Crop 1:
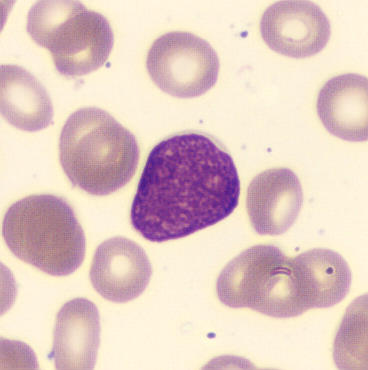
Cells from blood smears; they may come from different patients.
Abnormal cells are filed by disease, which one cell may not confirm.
Lymphoblast.
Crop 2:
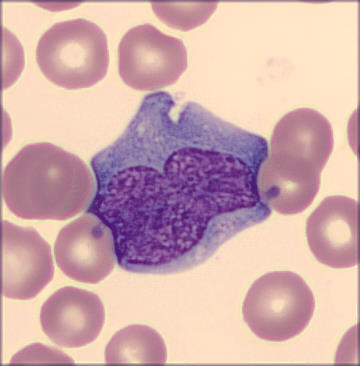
Hyperbasophilic/activated lymphocyte.
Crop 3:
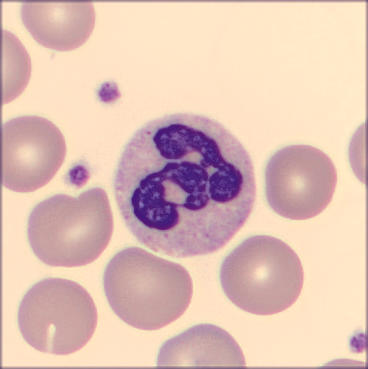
Neutrophil.
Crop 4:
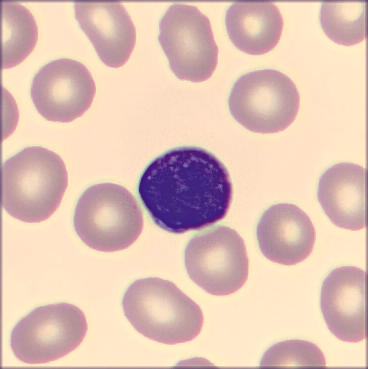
Chronic lymphocytic leukemia cell.